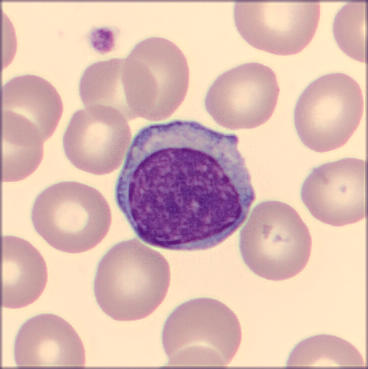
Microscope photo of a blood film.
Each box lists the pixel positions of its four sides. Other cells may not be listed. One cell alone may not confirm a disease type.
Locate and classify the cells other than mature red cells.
Lymphocyte: left=114, top=118, right=255, bottom=253